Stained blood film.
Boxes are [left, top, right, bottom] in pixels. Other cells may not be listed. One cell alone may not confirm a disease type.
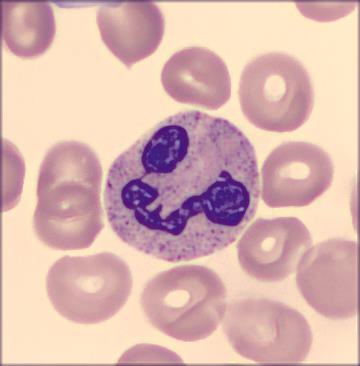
Neutrophil: [102, 109, 260, 264]